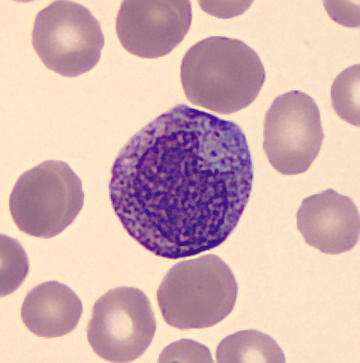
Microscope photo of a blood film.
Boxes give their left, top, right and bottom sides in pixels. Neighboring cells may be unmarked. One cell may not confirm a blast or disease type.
left=107, top=103, right=256, bottom=260: myelocyte